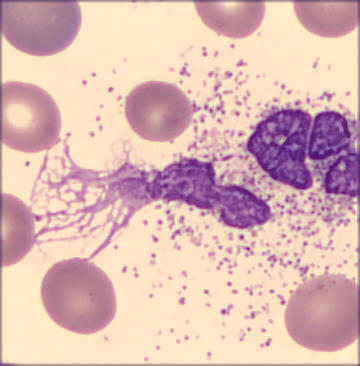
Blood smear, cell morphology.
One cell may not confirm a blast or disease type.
Lysed cell.